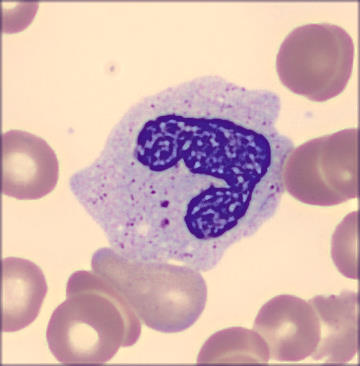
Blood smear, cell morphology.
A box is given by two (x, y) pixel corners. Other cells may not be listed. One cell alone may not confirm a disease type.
Neutrophil: (73, 72)-(287, 275)